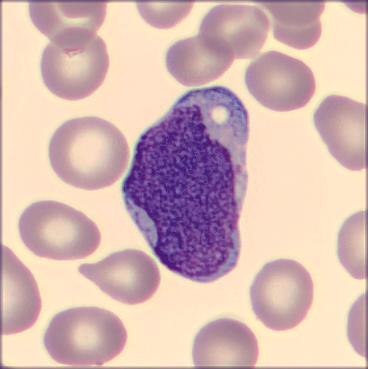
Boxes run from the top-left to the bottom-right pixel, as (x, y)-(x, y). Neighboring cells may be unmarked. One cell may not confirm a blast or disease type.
Peripheral blood smear.
Acute promyelocytic leukemia (AML-M3) cell: (119, 84)-(253, 287)